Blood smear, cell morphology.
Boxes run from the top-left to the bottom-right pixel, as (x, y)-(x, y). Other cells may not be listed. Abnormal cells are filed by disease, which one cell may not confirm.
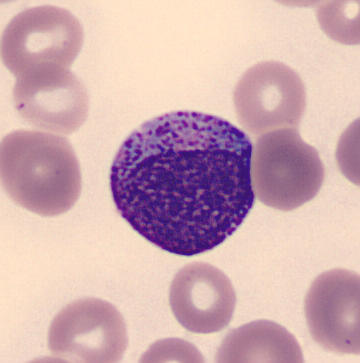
(94, 84)-(262, 257): myelocyte